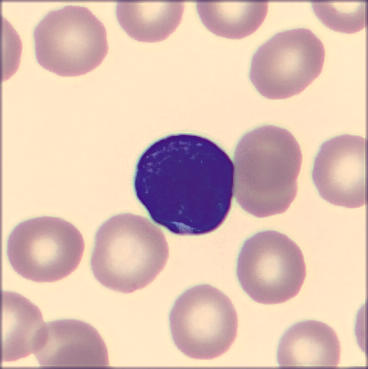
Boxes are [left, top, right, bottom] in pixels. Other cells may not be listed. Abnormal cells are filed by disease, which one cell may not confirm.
Stained blood film.
[132, 131, 235, 236]: lymphoblast